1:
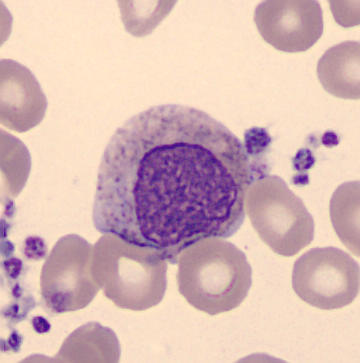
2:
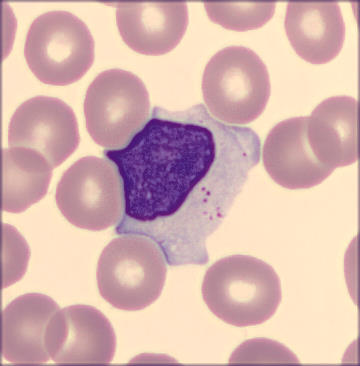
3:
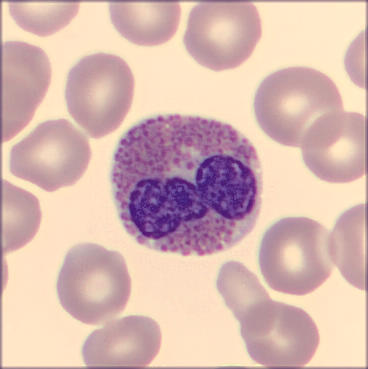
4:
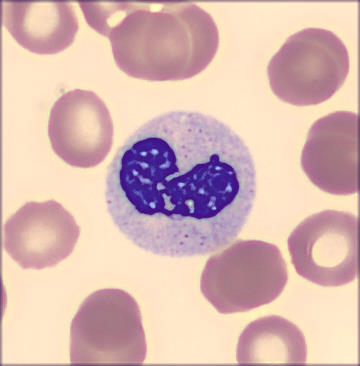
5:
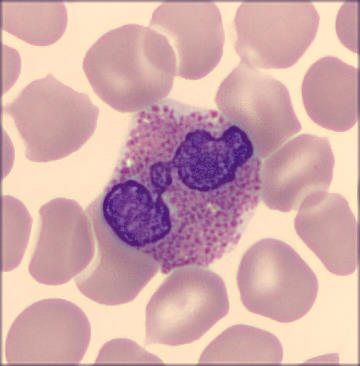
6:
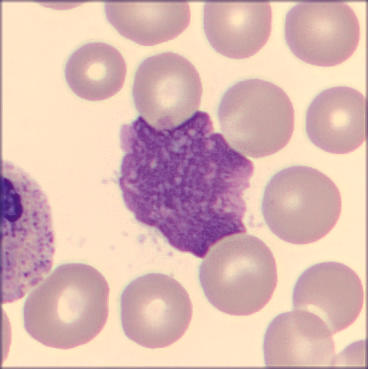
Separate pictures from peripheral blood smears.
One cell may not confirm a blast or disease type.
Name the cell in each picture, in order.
1: myelocyte
2: large granular lymphocyte
3: eosinophil
4: neutrophil
5: eosinophil
6: lysed cell